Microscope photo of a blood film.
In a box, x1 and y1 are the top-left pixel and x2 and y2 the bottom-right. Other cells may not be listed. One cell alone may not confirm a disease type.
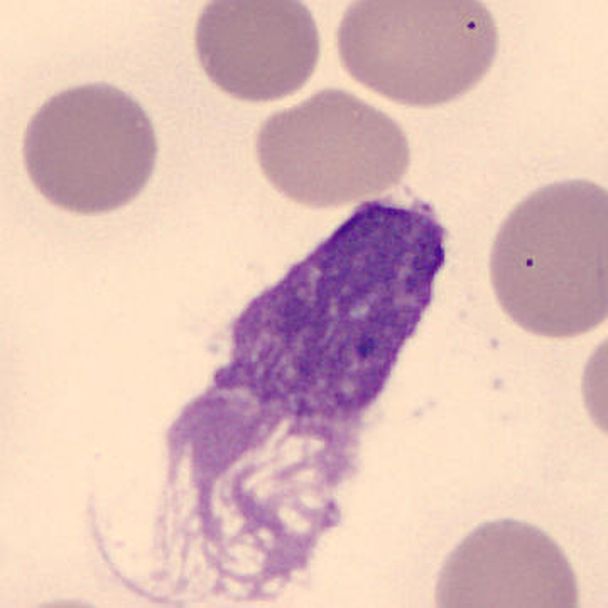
Lysed cell: x1=174 y1=195 x2=445 y2=598